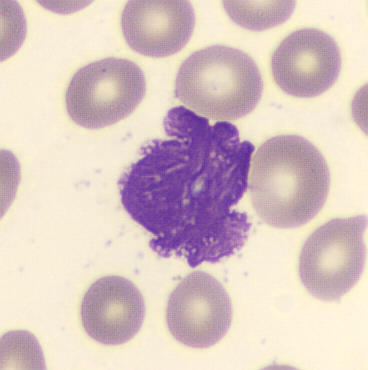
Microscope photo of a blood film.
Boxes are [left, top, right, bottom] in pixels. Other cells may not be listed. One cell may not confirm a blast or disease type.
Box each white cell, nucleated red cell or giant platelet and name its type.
Lysed cell: [116, 104, 261, 269]